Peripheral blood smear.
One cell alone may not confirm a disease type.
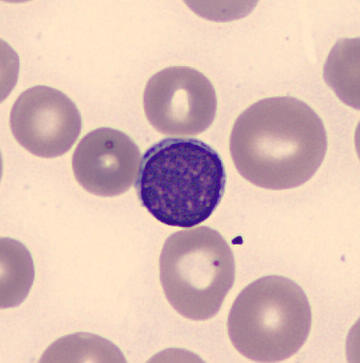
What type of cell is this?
Chronic lymphocytic leukemia cell.